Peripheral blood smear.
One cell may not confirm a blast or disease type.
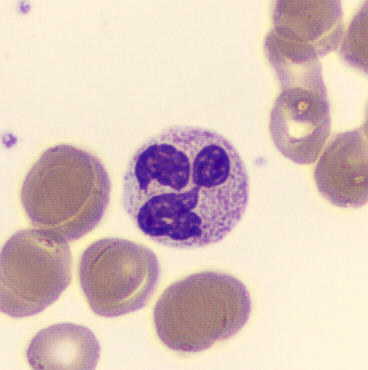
Neutrophil.